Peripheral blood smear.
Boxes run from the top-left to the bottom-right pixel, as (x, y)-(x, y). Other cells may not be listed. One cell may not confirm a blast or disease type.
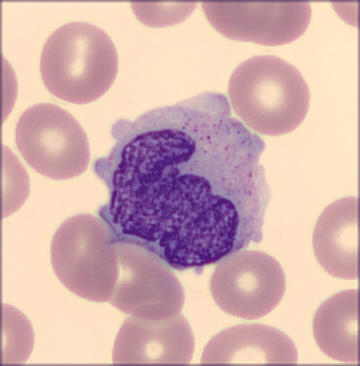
Monocyte: (94, 96)-(270, 274)